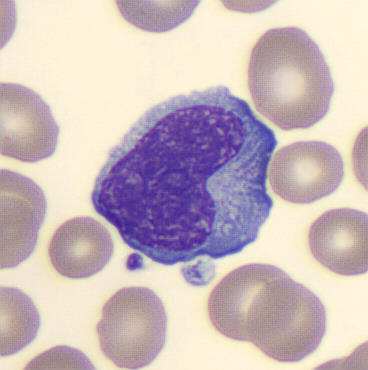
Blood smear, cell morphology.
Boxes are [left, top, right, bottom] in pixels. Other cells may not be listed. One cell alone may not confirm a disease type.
[89, 84, 277, 273]: hyperbasophilic/activated lymphocyte